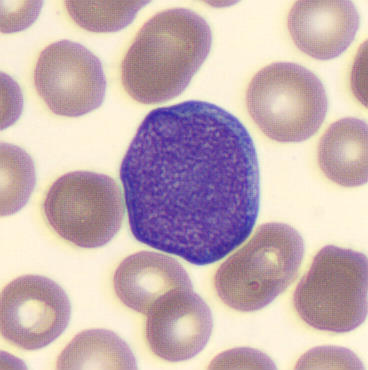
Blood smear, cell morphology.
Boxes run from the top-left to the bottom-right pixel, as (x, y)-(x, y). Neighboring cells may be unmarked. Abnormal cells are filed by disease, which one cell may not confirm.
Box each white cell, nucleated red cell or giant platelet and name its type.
Myeloblast: (116, 98)-(264, 266)